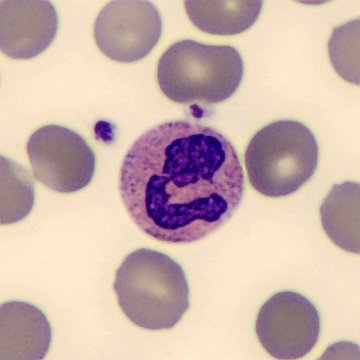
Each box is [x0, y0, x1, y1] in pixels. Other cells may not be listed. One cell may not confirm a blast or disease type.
Peripheral blood smear.
Neutrophil: [117, 117, 247, 246]